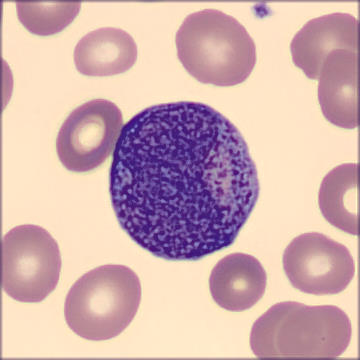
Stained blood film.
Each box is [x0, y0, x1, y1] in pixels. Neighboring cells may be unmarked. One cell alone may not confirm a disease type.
Acute promyelocytic leukemia (AML-M3) cell: [107, 98, 261, 263]